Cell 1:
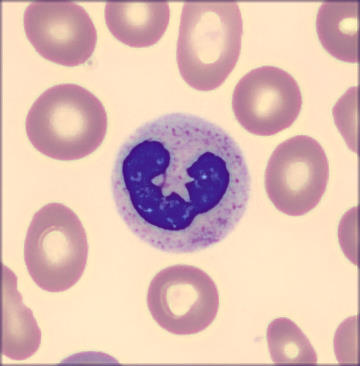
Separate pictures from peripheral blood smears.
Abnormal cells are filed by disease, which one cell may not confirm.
Neutrophil.
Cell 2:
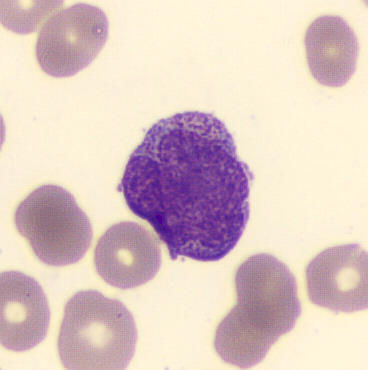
Acute promyelocytic leukemia (AML-M3) cell.
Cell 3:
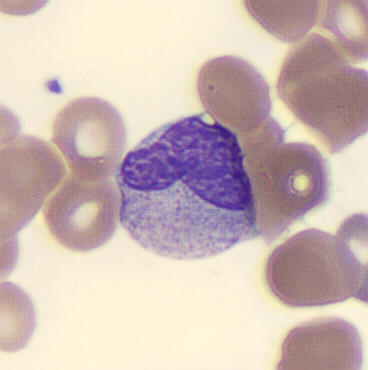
Metamyelocyte.
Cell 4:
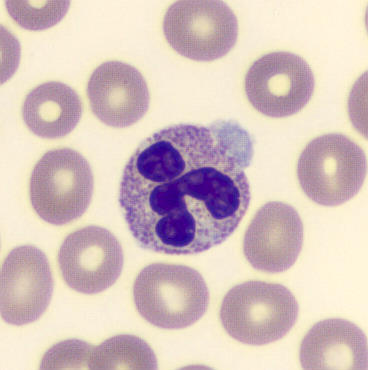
Neutrophil.
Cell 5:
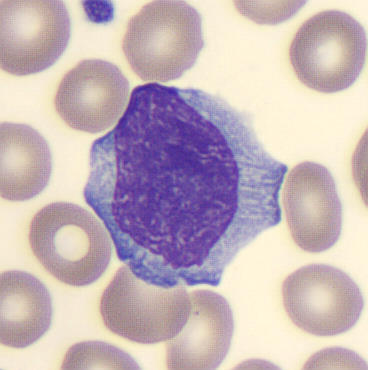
Hyperbasophilic/activated lymphocyte.
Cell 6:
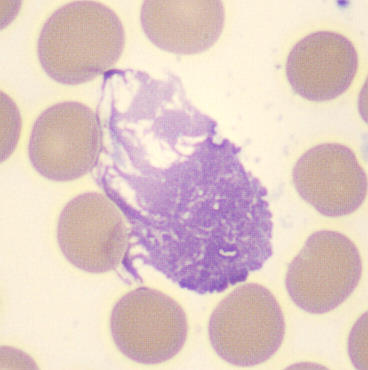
Lysed cell.